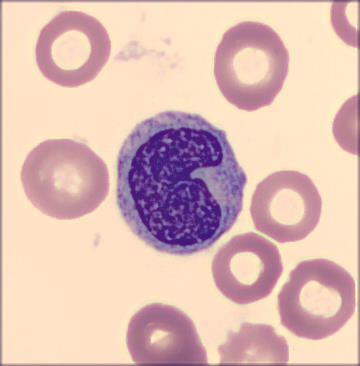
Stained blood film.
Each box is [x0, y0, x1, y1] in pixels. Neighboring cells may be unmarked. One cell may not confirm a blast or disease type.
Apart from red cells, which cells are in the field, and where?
Monocyte: [114, 105, 246, 258]